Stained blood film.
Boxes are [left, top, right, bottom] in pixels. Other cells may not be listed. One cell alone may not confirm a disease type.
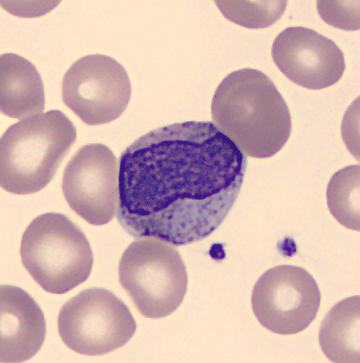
Metamyelocyte: [116, 118, 248, 247]